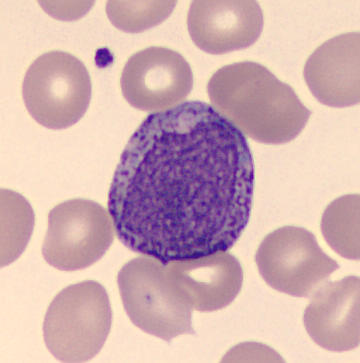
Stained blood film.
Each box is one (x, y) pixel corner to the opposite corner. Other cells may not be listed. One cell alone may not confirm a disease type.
Myelocyte: (105, 100) to (256, 266)